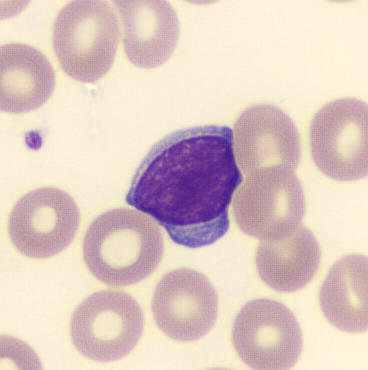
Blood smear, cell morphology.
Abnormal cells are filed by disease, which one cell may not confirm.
Cell type: hyperbasophilic/activated lymphocyte.